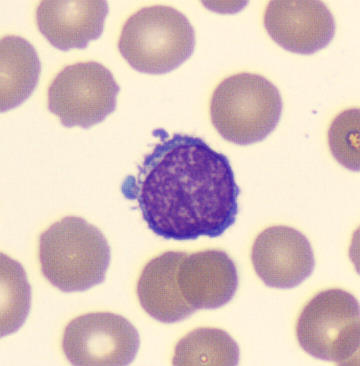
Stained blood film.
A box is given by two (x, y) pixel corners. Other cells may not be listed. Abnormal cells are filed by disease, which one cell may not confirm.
Lymphocyte: (125, 130)-(244, 244)